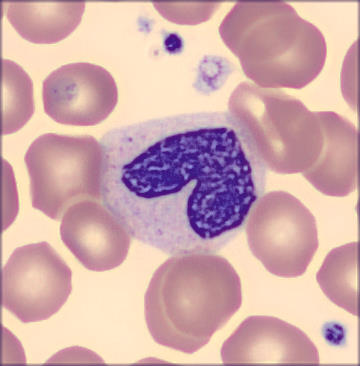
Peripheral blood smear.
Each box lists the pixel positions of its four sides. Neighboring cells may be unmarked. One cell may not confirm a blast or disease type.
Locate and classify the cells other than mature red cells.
Metamyelocyte: left=97, top=108, right=257, bottom=258